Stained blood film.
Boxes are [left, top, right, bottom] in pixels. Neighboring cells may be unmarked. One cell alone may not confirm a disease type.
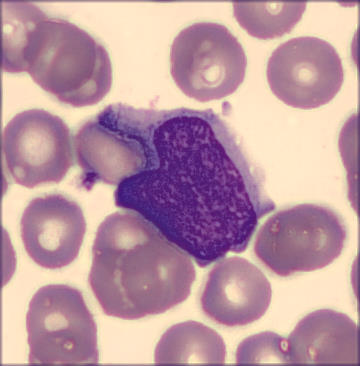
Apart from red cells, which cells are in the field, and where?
Hyperbasophilic/activated lymphocyte: [113, 108, 270, 265]